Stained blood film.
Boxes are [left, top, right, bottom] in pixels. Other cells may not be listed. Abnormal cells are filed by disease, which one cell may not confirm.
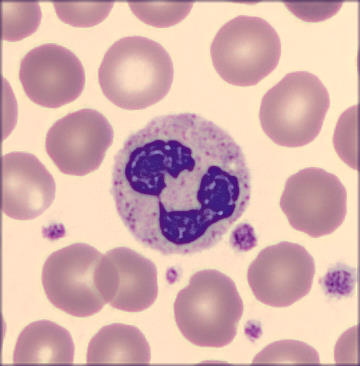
Neutrophil: [109, 112, 251, 258]